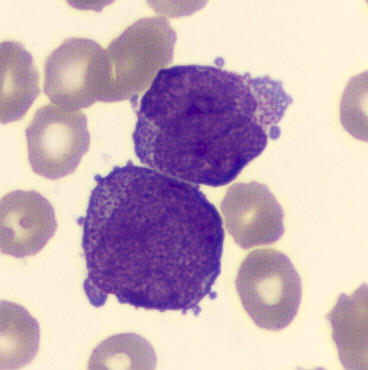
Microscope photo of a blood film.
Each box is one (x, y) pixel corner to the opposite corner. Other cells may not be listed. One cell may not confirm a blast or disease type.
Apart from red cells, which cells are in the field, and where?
Acute promyelocytic leukemia (AML-M3) cell: (76, 162) to (226, 314)
Acute promyelocytic leukemia (AML-M3) cell: (128, 59) to (293, 188)